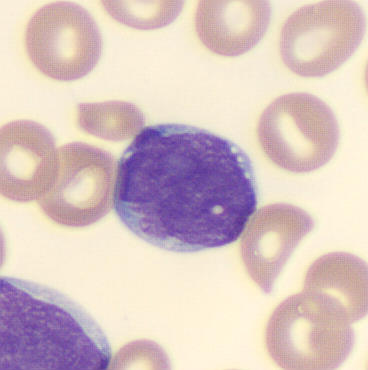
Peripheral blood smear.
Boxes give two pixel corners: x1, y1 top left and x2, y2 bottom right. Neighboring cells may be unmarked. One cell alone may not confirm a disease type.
Lymphoblast: x1=109 y1=119 x2=261 y2=257